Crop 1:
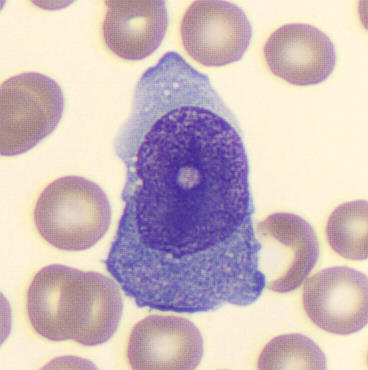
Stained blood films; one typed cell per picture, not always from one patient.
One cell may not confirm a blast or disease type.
Monoblast.
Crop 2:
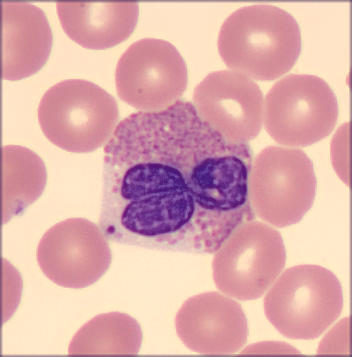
Eosinophil.
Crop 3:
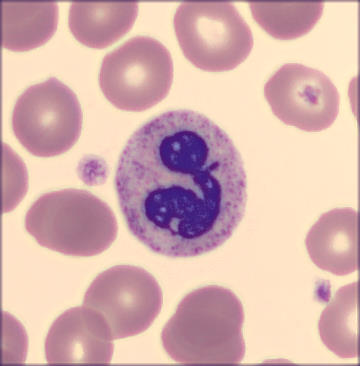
Neutrophil.
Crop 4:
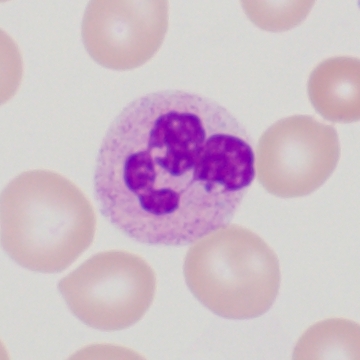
Neutrophil.